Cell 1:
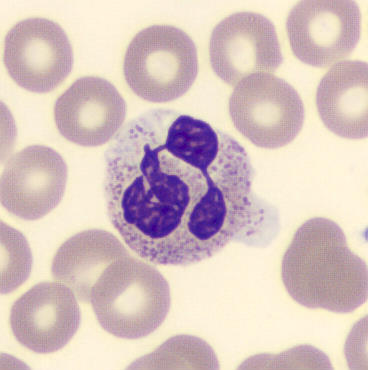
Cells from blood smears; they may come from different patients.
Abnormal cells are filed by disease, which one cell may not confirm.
Neutrophil.
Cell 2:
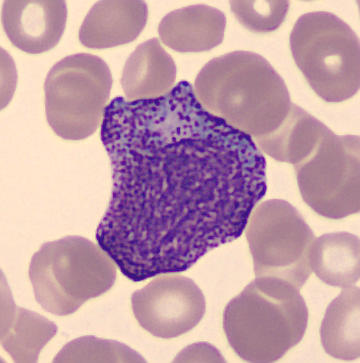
Promyelocyte.